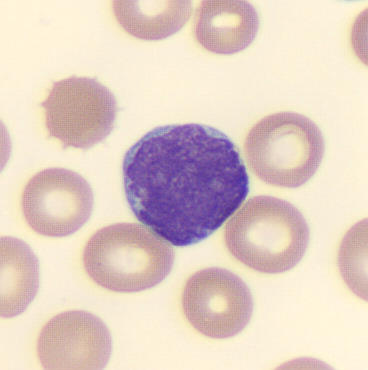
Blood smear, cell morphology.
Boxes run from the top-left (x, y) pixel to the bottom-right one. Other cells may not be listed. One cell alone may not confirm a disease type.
Lymphoblast: (120, 118) to (251, 247)